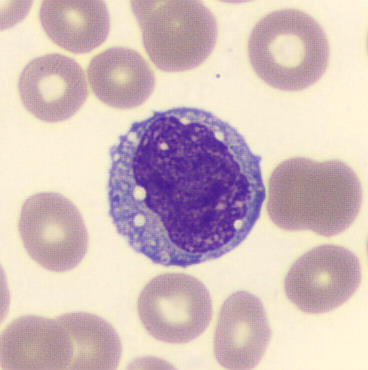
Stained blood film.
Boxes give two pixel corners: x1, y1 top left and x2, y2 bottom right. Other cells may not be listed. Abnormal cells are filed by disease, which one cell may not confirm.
x1=103 y1=104 x2=267 y2=269: monocyte